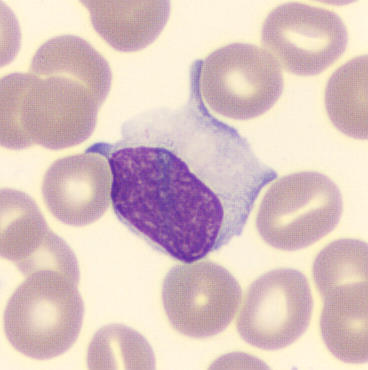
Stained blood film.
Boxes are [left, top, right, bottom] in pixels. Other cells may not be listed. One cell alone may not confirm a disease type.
Hyperbasophilic/activated lymphocyte: [101, 104, 262, 262]